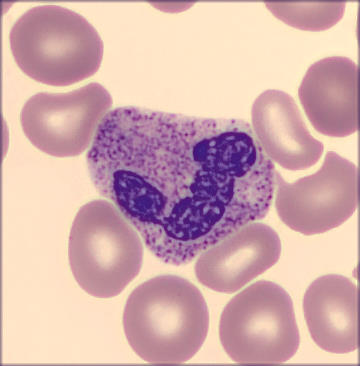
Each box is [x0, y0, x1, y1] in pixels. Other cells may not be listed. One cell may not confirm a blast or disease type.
Peripheral blood smear.
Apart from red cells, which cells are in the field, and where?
Neutrophil: [86, 104, 270, 267]